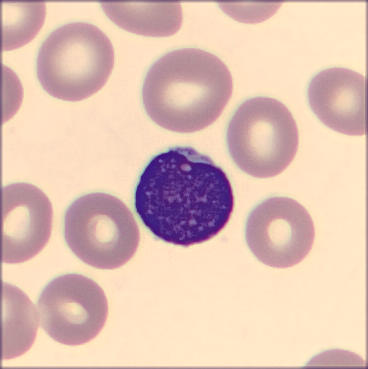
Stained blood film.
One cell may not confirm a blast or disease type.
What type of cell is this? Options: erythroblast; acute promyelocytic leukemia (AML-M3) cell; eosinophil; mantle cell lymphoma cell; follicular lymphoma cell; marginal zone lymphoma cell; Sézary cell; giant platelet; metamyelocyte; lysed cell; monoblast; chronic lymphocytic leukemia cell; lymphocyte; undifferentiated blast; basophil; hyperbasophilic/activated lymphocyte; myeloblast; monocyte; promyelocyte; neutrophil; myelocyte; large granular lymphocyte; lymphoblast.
Lymphoblast.